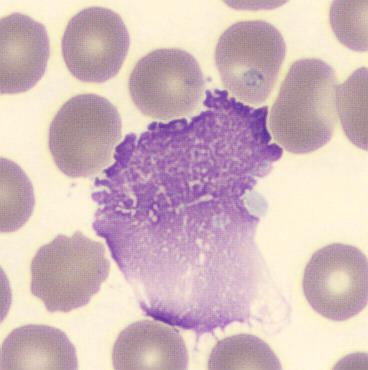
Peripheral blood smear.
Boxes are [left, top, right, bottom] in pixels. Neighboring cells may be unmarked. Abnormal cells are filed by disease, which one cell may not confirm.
[88, 85, 278, 335]: lysed cell